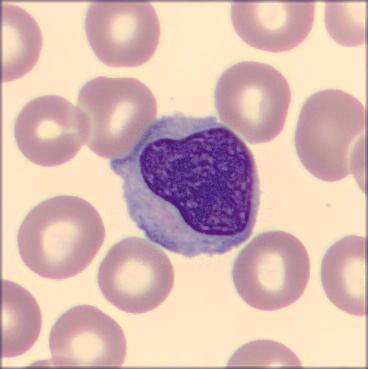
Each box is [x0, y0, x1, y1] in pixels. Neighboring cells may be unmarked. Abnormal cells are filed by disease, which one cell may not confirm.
Microscope photo of a blood film.
Hyperbasophilic/activated lymphocyte: [116, 112, 261, 260]